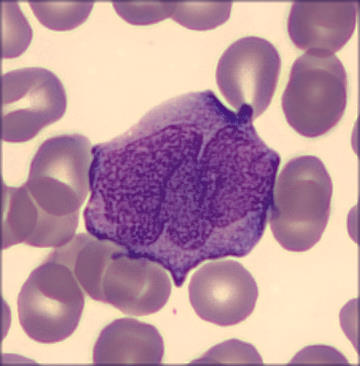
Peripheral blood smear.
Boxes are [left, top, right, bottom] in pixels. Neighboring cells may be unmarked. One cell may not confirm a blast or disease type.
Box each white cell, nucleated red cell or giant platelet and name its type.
Acute promyelocytic leukemia (AML-M3) cell: [83, 92, 280, 282]